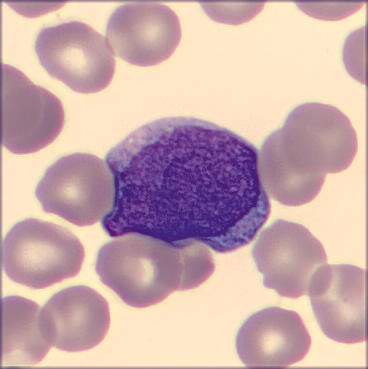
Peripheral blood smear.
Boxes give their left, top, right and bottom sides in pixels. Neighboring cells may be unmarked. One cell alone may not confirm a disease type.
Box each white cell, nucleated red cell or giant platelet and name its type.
Myeloblast: left=99, top=116, right=270, bottom=259